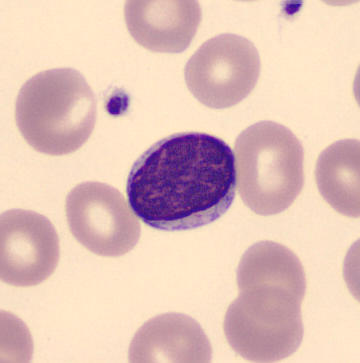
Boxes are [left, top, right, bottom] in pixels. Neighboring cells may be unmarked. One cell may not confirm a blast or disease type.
Stained blood film.
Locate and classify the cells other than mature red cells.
Chronic lymphocytic leukemia cell: [125, 131, 237, 233]